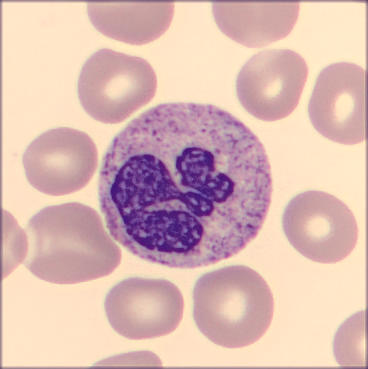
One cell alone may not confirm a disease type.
Stained blood film.
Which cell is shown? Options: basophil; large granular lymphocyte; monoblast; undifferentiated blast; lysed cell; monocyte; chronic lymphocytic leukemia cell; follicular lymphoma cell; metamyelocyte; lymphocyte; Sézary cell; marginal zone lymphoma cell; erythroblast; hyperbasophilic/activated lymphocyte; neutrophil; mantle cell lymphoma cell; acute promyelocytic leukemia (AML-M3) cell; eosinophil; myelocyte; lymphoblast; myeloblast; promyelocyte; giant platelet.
The cell is a neutrophil.